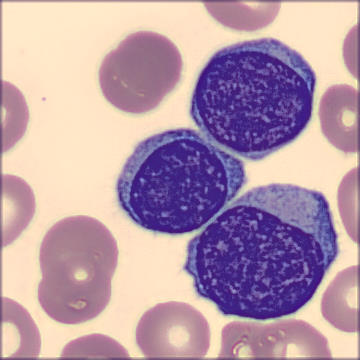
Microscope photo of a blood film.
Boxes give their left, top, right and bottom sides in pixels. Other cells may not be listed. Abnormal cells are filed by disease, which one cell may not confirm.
Lymphocyte: left=115, top=126, right=246, bottom=236
Hyperbasophilic/activated lymphocyte: left=185, top=183, right=339, bottom=321
Lymphocyte: left=202, top=33, right=304, bottom=147
3 cells are marked: lymphocyte (2) and hyperbasophilic/activated lymphocyte (1).